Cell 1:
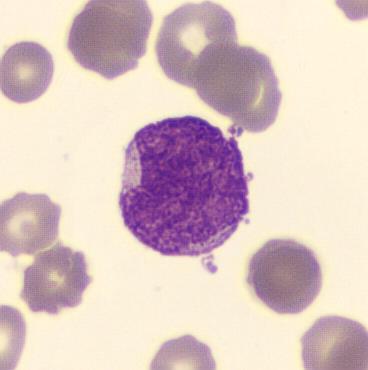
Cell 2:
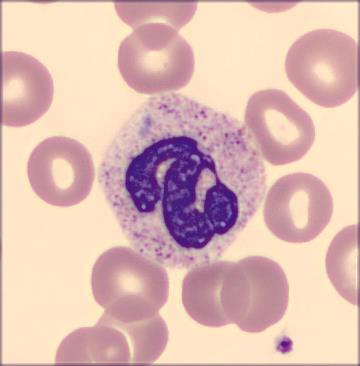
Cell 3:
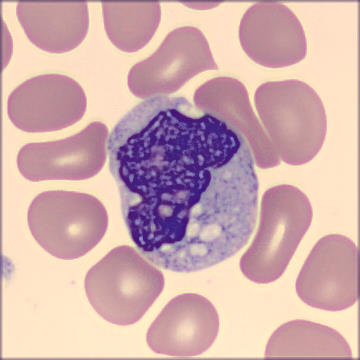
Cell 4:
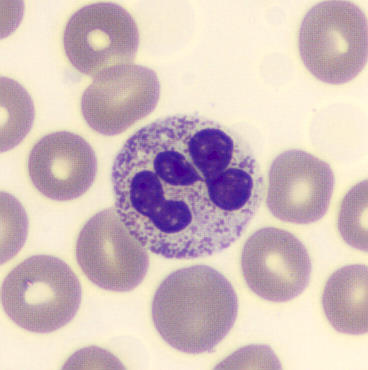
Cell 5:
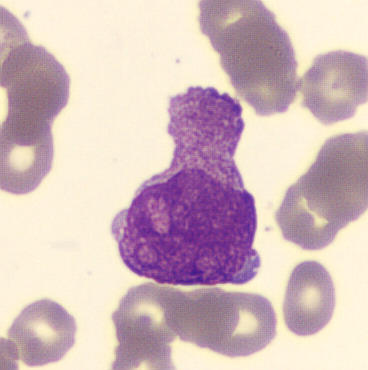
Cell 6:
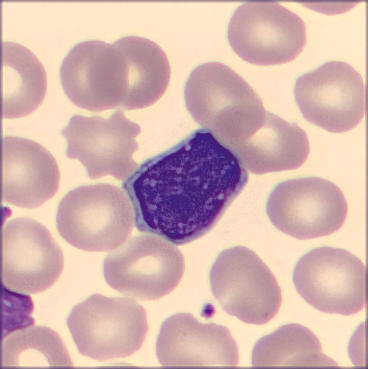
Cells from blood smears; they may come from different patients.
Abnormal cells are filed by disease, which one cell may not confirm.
Cell 1: acute promyelocytic leukemia (AML-M3) cell
Cell 2: neutrophil
Cell 3: monocyte
Cell 4: neutrophil
Cell 5: lysed cell
Cell 6: chronic lymphocytic leukemia cell